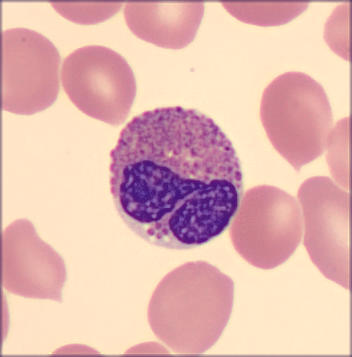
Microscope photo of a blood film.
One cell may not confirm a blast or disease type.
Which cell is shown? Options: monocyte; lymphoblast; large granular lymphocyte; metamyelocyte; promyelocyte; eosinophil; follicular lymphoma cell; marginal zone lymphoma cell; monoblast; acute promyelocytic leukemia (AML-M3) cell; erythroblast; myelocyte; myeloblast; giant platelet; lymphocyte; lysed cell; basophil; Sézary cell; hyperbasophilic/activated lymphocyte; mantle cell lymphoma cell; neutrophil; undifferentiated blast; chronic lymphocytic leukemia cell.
The cell is an eosinophil.